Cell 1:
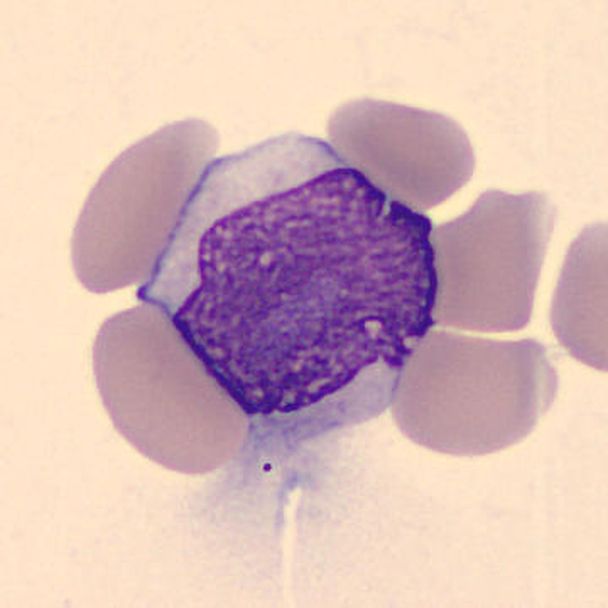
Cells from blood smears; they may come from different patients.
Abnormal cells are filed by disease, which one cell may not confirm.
Monocyte.
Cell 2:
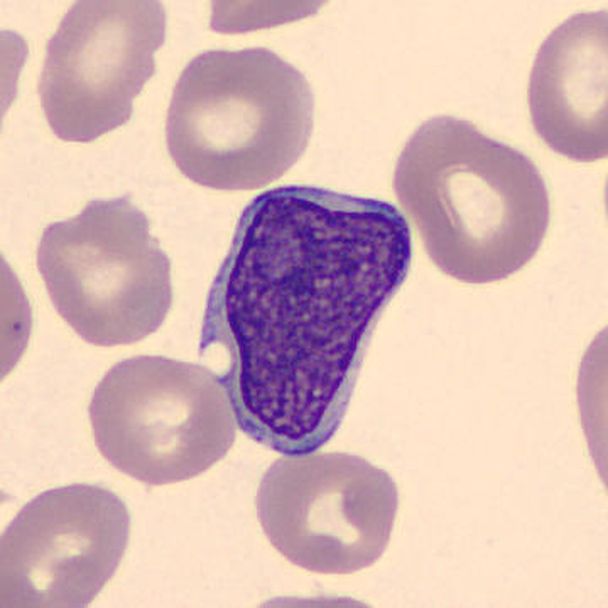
Monoblast.